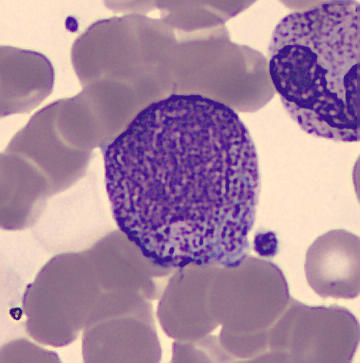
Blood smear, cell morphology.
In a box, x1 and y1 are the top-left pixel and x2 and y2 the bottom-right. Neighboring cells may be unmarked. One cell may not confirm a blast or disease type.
Promyelocyte: x1=102 y1=93 x2=262 y2=271